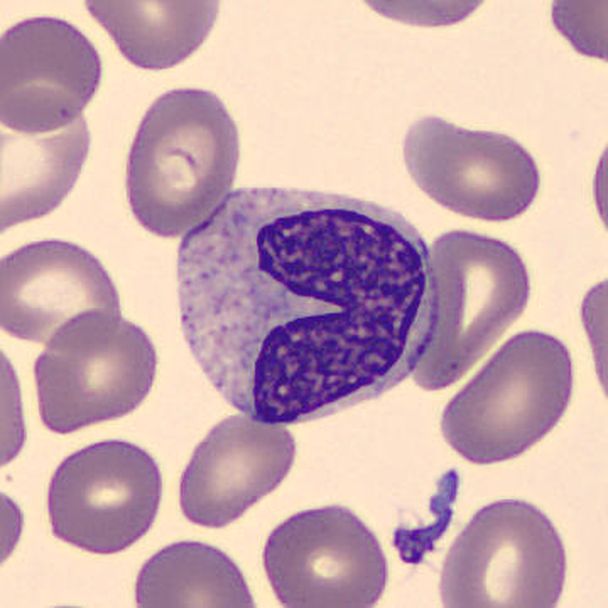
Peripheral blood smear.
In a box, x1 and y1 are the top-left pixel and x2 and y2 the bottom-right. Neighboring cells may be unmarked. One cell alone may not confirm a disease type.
x1=174 y1=185 x2=441 y2=428: metamyelocyte